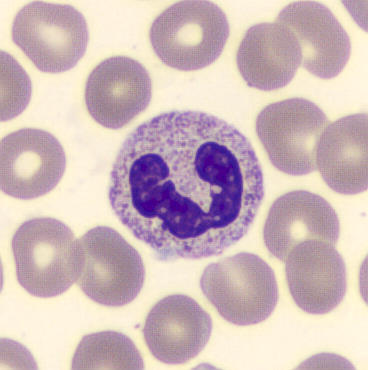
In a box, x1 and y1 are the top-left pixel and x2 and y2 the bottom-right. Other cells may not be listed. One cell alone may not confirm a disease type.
Blood smear, cell morphology.
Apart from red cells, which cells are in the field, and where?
Neutrophil: x1=107 y1=108 x2=266 y2=263